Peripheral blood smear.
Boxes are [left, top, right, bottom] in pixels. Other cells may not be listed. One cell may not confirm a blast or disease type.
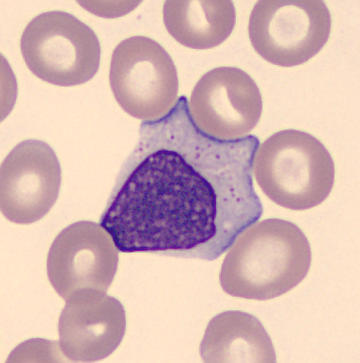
Hyperbasophilic/activated lymphocyte: [100, 97, 260, 262]